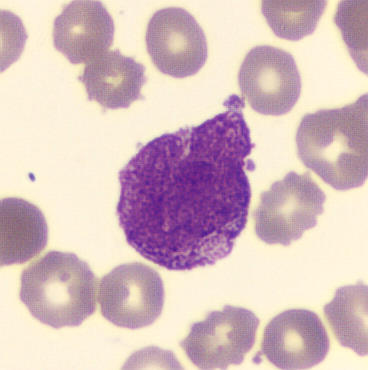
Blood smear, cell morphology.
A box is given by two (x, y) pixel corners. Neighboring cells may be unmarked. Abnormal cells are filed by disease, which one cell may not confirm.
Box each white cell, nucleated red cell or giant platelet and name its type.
Acute promyelocytic leukemia (AML-M3) cell: (113, 106)-(257, 274)